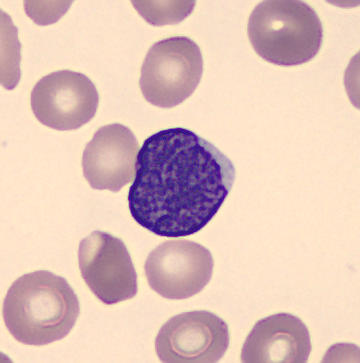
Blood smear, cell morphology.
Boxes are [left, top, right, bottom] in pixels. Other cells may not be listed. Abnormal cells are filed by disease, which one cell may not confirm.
Lymphoblast: [126, 125, 236, 238]